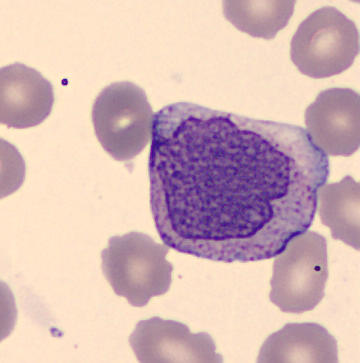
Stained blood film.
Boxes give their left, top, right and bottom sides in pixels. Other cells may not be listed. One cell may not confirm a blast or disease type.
Acute promyelocytic leukemia (AML-M3) cell: left=146, top=99, right=325, bottom=264